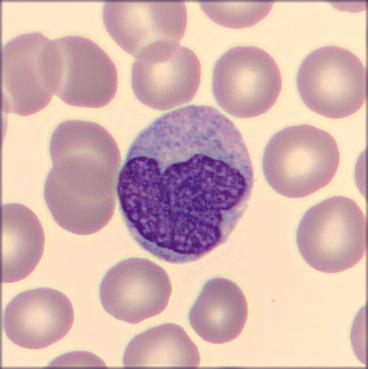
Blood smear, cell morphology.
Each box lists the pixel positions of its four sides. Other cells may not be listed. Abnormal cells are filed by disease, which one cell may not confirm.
Monocyte: left=115, top=105, right=256, bottom=265